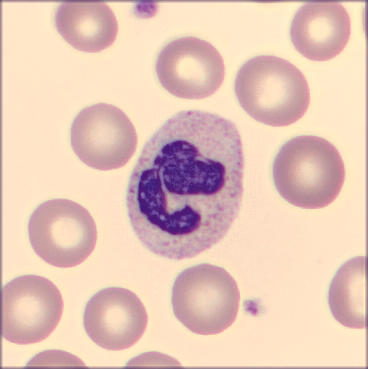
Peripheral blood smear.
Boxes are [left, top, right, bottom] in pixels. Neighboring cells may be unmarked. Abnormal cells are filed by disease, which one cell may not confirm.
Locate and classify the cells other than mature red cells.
Neutrophil: [125, 107, 245, 259]